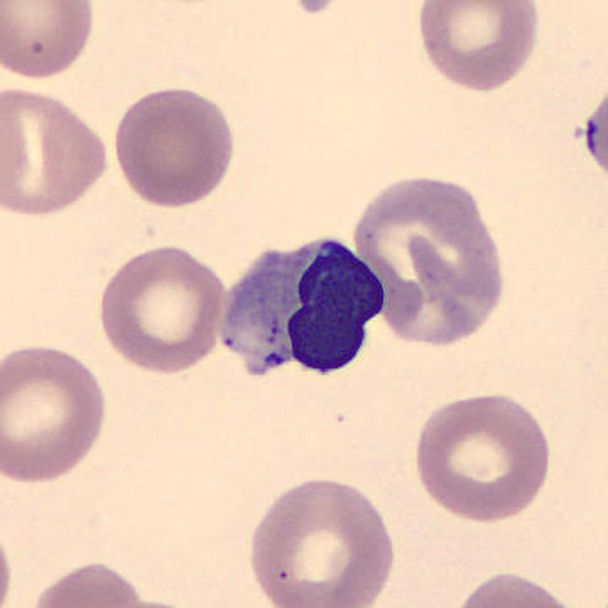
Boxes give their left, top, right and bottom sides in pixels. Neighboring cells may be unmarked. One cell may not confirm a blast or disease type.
Stained blood film.
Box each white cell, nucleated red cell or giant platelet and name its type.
Erythroblast: left=221, top=234, right=382, bottom=376